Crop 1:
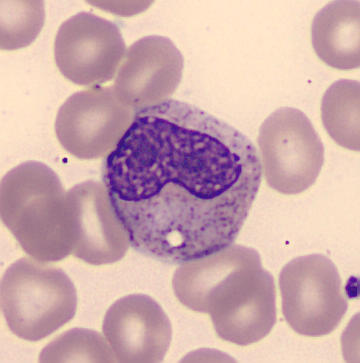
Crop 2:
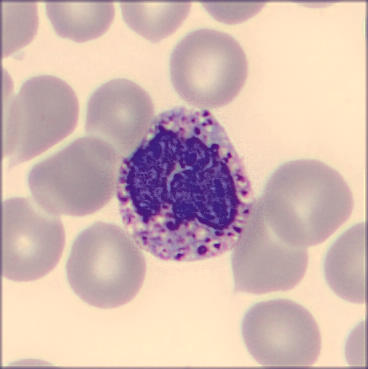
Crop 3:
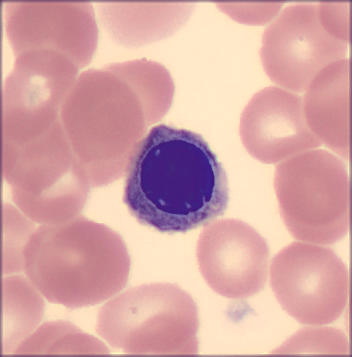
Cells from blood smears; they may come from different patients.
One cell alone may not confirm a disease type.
Crop 1: metamyelocyte
Crop 2: basophil
Crop 3: erythroblast